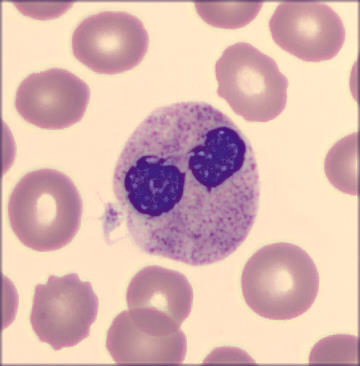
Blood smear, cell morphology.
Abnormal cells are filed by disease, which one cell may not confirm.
This is a neutrophil.